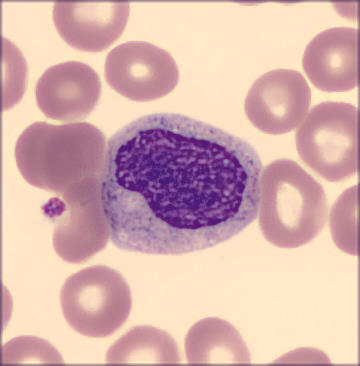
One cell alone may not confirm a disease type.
Blood smear, cell morphology.
Cell type: metamyelocyte.